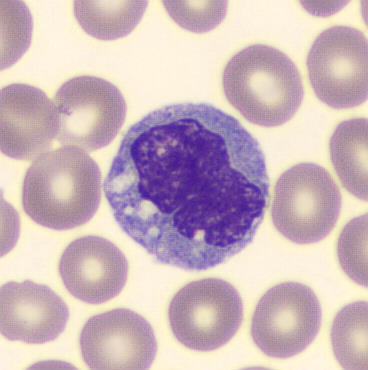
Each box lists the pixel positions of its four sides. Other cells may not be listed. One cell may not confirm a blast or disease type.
Peripheral blood smear.
left=101, top=99, right=273, bottom=274: monocyte